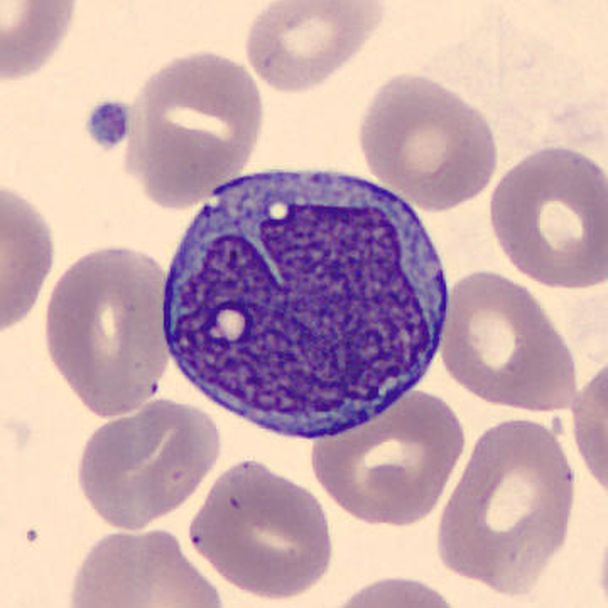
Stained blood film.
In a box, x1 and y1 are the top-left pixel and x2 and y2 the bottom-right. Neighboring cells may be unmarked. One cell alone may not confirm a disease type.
Myeloblast: x1=162 y1=164 x2=451 y2=440